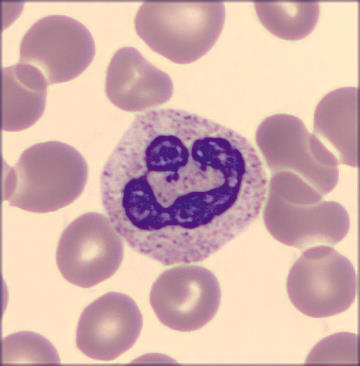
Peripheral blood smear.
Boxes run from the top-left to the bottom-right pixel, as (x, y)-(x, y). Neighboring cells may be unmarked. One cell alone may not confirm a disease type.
(98, 106)-(266, 267): neutrophil